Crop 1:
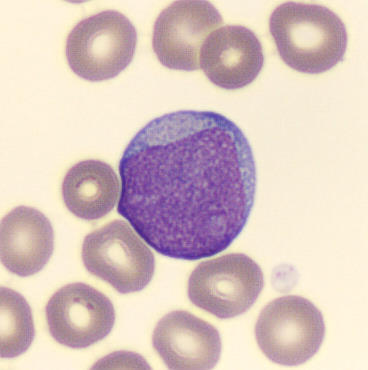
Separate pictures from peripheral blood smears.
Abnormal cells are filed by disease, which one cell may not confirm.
Undifferentiated blast.
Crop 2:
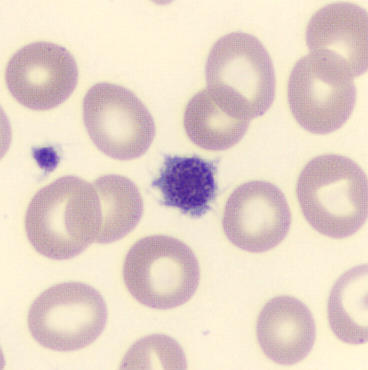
Giant platelet.